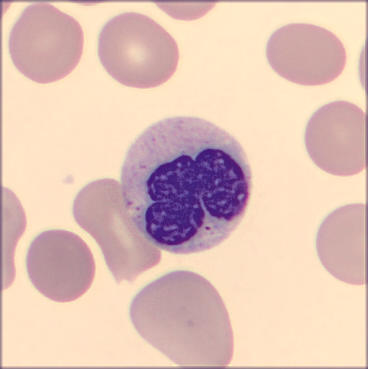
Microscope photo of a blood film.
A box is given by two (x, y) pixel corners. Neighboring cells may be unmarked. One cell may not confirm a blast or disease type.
Neutrophil: (120, 115)-(254, 257)